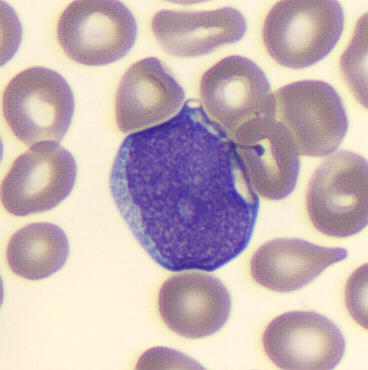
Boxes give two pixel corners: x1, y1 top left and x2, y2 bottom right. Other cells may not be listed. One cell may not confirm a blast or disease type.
Stained blood film.
Myeloblast: x1=104 y1=101 x2=263 y2=277